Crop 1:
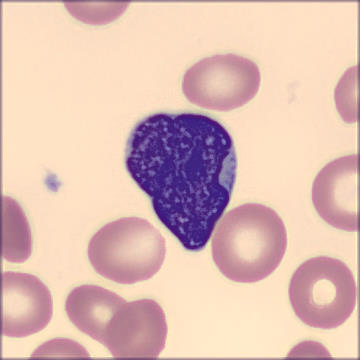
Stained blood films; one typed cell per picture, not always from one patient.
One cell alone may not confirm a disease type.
Undifferentiated blast.
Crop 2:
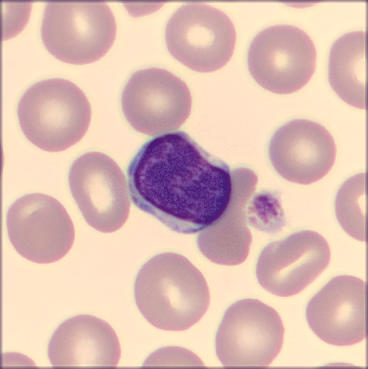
Chronic lymphocytic leukemia cell.